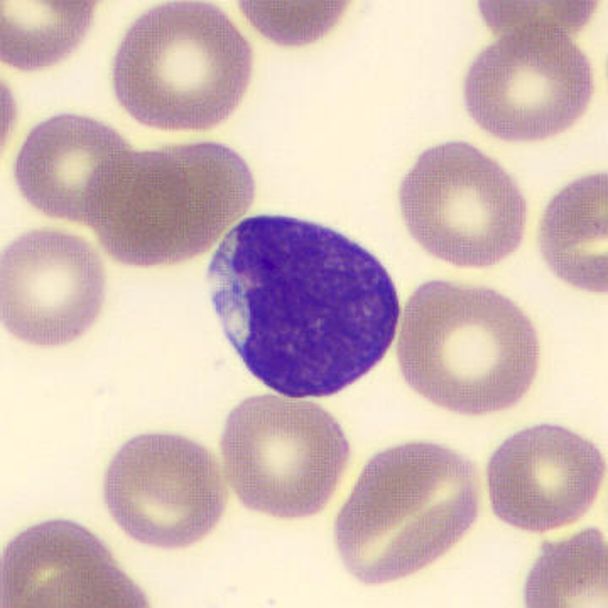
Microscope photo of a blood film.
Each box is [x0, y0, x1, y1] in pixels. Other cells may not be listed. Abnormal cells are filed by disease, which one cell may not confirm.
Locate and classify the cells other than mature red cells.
Undifferentiated blast: [202, 218, 399, 408]